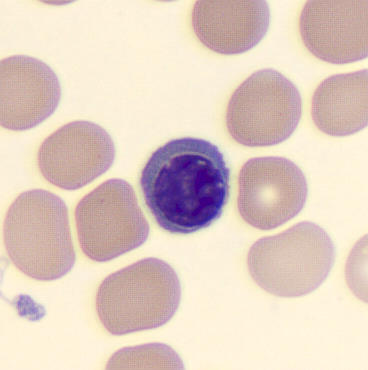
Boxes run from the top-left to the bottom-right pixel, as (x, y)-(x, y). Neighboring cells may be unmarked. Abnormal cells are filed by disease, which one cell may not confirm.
Microscope photo of a blood film.
Erythroblast: (139, 133)-(232, 235)